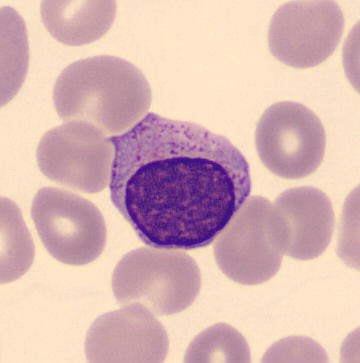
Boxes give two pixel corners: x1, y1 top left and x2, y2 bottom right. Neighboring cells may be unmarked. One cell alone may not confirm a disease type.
Blood smear, cell morphology.
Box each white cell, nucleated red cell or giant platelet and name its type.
Large granular lymphocyte: x1=106 y1=112 x2=249 y2=252